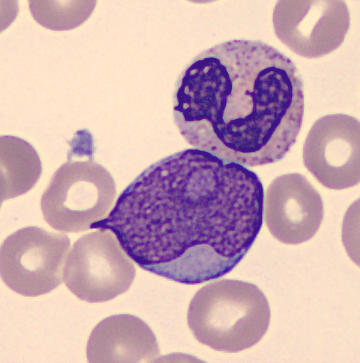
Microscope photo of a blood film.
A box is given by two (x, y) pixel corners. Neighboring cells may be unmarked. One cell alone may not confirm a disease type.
Myeloblast: (108, 147)-(263, 287)